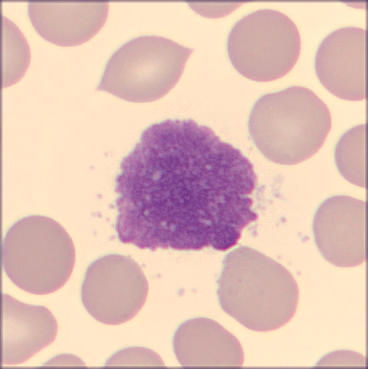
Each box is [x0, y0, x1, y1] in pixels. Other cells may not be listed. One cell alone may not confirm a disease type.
Blood smear, cell morphology.
Lysed cell: [113, 118, 258, 255]